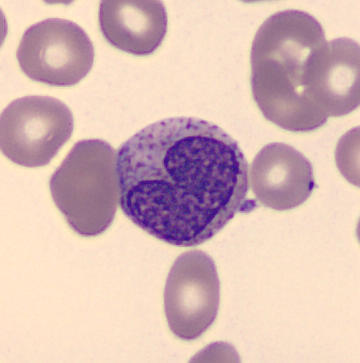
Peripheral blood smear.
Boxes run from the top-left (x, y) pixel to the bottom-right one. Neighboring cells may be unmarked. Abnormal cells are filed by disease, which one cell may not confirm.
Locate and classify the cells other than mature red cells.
Metamyelocyte: (113, 114) to (252, 249)